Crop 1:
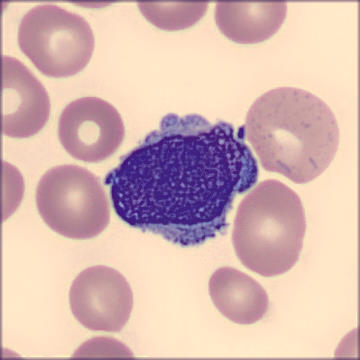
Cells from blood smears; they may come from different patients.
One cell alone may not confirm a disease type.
Acute promyelocytic leukemia (AML-M3) cell.
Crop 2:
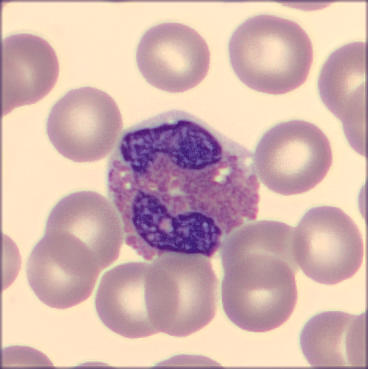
Eosinophil.
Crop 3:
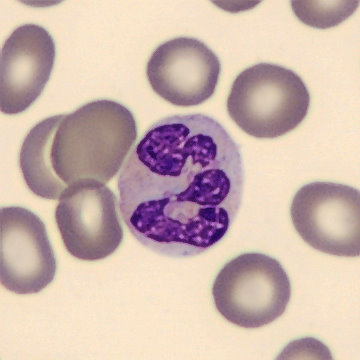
Neutrophil.